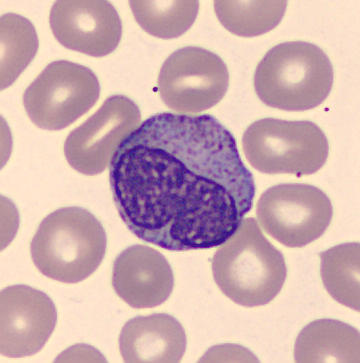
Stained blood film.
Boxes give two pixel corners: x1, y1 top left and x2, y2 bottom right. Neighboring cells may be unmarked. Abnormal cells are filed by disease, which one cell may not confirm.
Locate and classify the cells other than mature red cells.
Metamyelocyte: x1=107 y1=107 x2=255 y2=253